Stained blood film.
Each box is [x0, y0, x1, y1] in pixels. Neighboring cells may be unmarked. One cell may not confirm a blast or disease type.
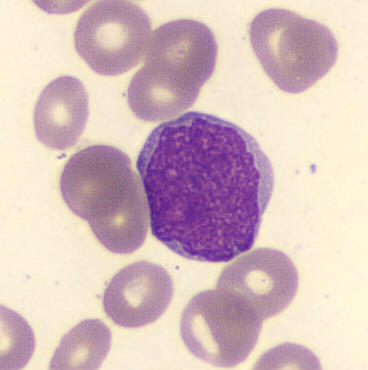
Myeloblast: [134, 108, 276, 265]